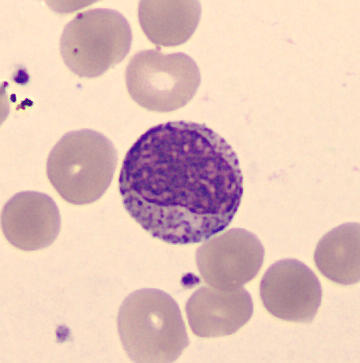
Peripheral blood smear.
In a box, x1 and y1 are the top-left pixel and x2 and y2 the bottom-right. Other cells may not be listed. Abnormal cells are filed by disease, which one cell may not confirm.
x1=117 y1=118 x2=246 y2=247: myelocyte